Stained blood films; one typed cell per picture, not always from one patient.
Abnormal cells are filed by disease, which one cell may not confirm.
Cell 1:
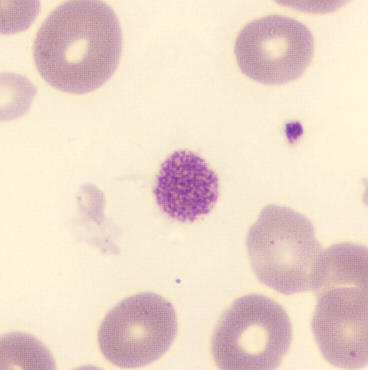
Giant platelet.
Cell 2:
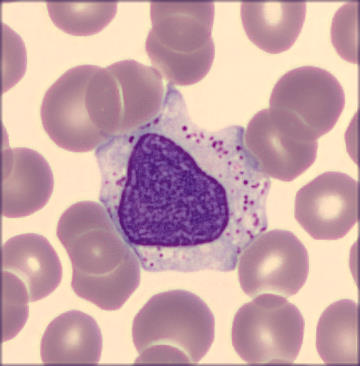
Large granular lymphocyte.